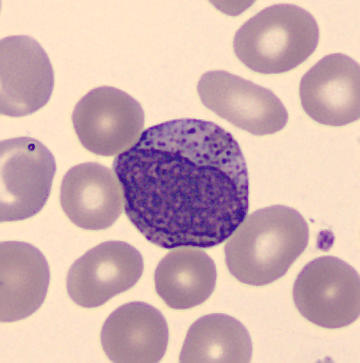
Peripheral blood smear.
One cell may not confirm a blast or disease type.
Classified as a myelocyte.